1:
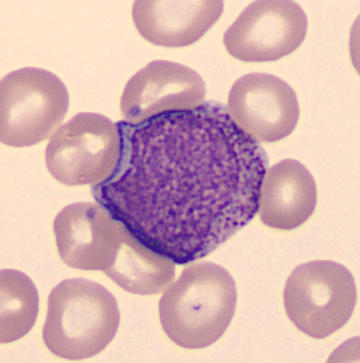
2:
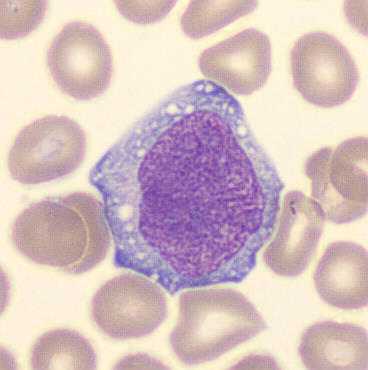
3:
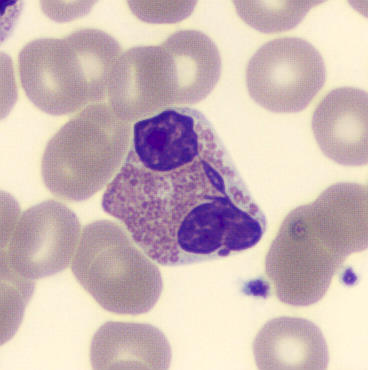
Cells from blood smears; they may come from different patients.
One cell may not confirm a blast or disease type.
1: promyelocyte
2: monoblast
3: eosinophil